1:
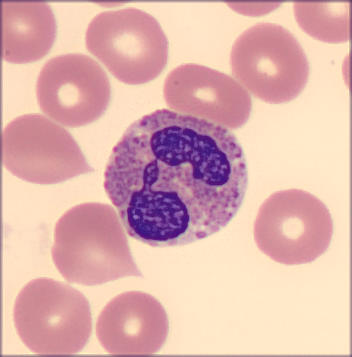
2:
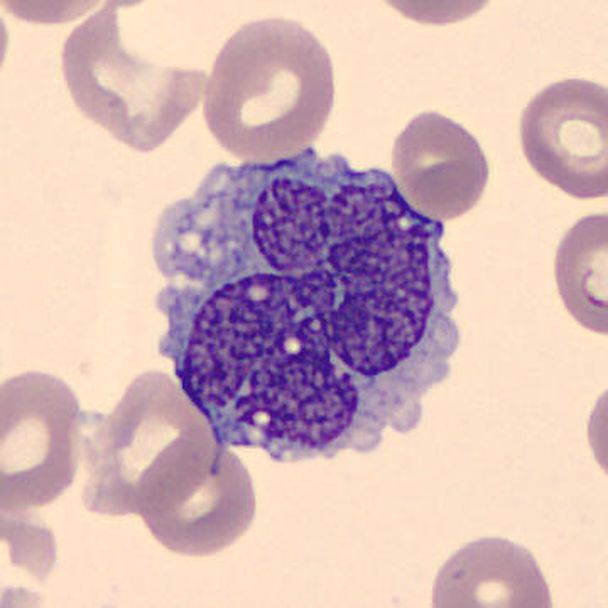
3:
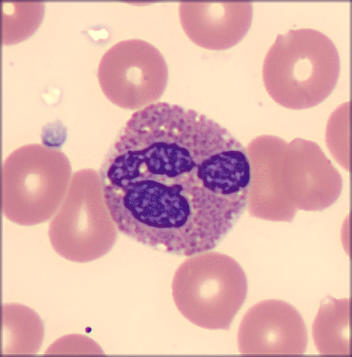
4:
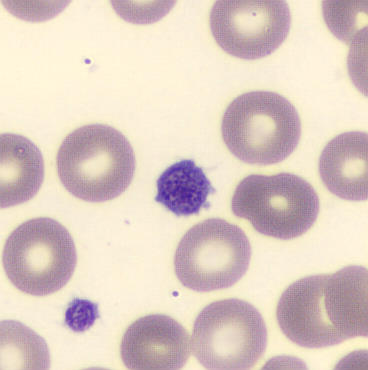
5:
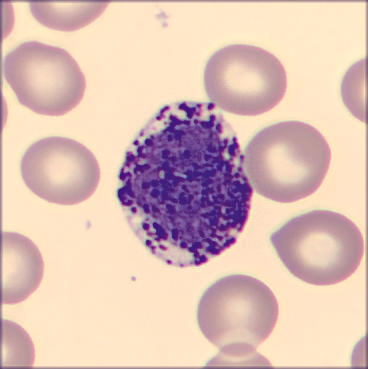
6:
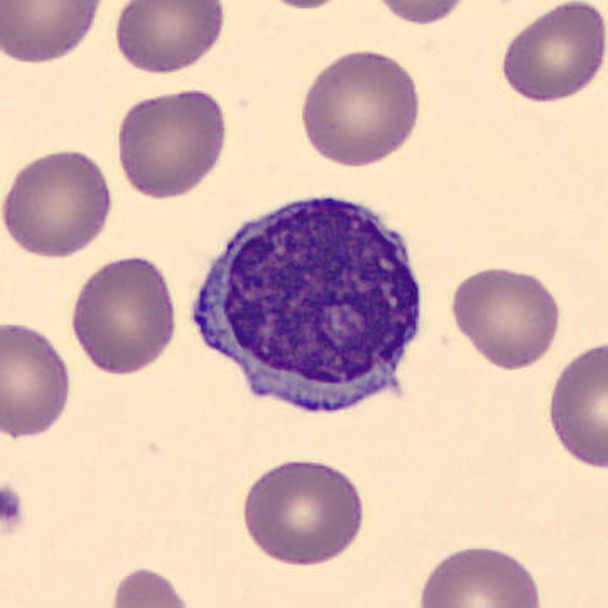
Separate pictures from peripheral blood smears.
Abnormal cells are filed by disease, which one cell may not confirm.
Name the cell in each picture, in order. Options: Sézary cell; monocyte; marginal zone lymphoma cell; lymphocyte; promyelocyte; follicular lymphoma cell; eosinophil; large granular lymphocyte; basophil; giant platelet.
1: eosinophil
2: monocyte
3: eosinophil
4: giant platelet
5: basophil
6: marginal zone lymphoma cell